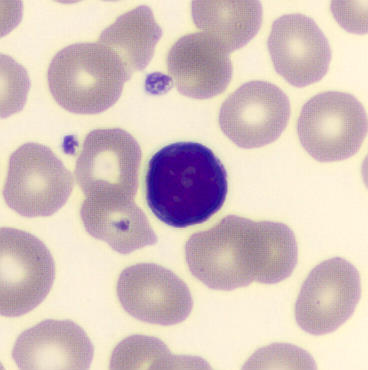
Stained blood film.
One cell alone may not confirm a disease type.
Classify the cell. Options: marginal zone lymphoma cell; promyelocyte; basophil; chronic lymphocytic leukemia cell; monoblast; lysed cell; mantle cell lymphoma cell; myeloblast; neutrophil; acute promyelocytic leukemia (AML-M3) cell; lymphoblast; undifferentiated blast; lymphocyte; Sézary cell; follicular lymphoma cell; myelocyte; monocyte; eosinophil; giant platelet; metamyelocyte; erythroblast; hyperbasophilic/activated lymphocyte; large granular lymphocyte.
Chronic lymphocytic leukemia cell.